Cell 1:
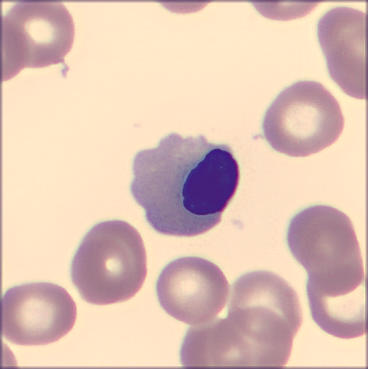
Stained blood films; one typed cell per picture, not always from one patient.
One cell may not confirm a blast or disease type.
Erythroblast.
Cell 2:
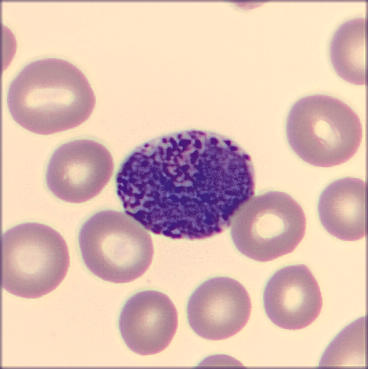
Basophil.
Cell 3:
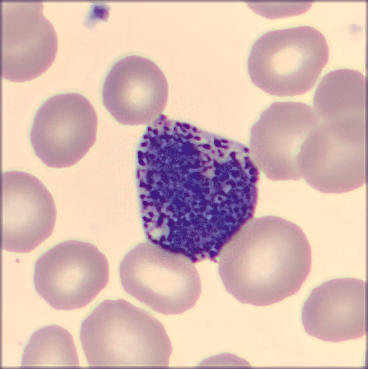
Basophil.
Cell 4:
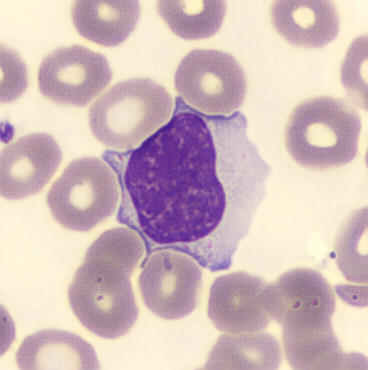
Hyperbasophilic/activated lymphocyte.
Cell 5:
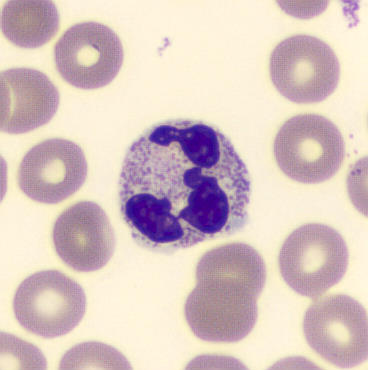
Neutrophil.
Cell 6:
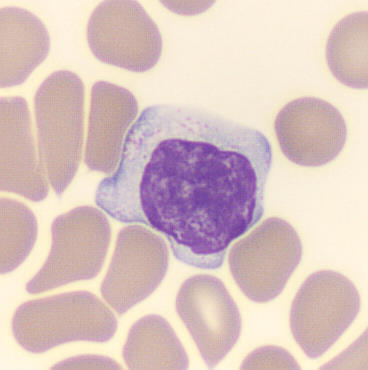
Large granular lymphocyte.